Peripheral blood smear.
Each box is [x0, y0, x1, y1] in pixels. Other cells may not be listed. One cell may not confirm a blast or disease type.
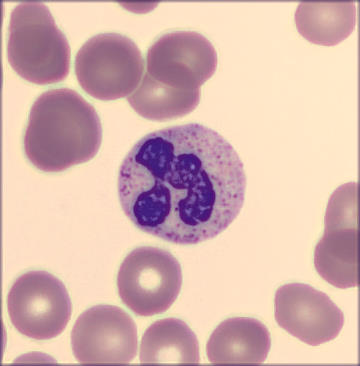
Neutrophil: [117, 121, 248, 247]